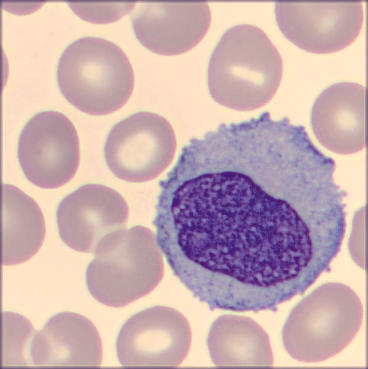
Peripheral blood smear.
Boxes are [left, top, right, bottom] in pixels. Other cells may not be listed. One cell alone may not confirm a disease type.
Monocyte: [153, 112, 344, 315]